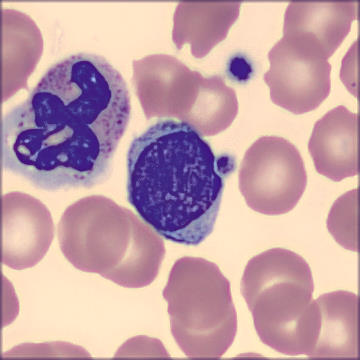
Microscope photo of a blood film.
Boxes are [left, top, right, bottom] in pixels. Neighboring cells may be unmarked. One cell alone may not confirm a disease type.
Chronic lymphocytic leukemia cell: [124, 119, 224, 245]